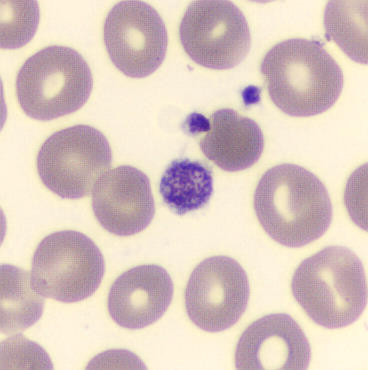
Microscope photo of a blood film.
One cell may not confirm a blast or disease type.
Cell type: giant platelet.